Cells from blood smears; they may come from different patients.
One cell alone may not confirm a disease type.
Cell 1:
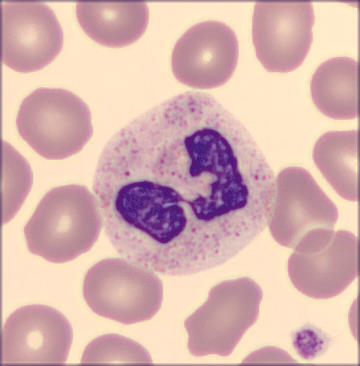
Neutrophil.
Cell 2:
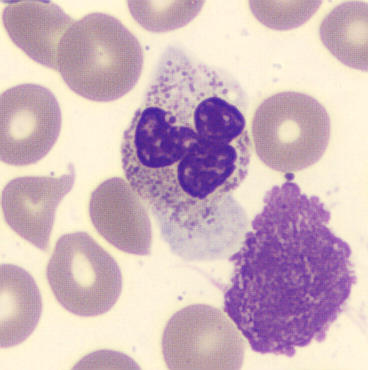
Neutrophil.
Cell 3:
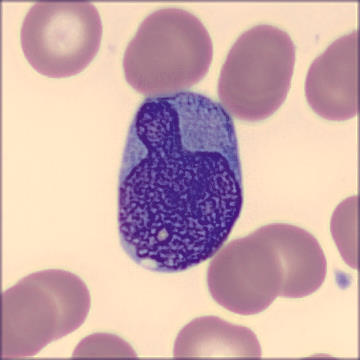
Myeloblast.
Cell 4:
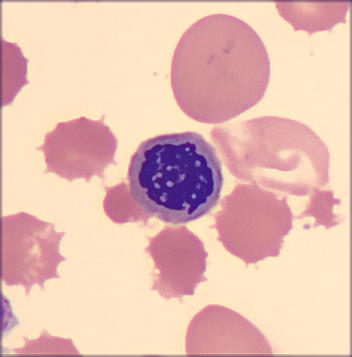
Erythroblast.